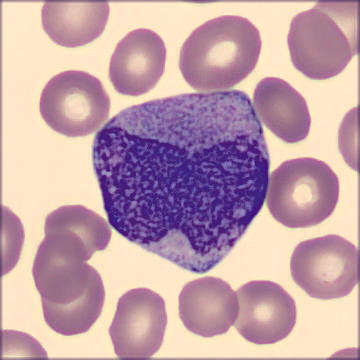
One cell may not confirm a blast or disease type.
Microscope photo of a blood film.
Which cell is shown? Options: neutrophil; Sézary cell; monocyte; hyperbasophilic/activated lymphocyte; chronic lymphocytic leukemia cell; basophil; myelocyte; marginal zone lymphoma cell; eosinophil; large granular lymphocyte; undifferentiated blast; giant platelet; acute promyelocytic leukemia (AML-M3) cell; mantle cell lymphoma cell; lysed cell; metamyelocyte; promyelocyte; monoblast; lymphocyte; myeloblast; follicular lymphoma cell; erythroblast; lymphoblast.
Acute promyelocytic leukemia (AML-M3) cell.